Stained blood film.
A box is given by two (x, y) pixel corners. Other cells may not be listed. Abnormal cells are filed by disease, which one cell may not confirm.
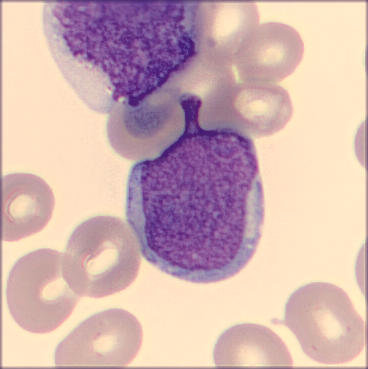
(40, 1)-(208, 121): monoblast
(123, 119)-(264, 287): monoblast